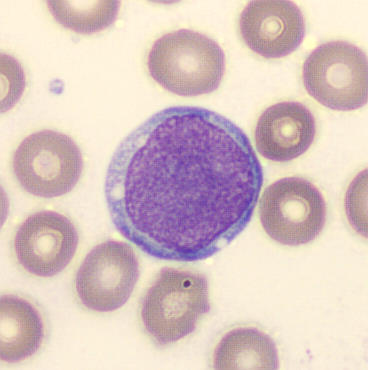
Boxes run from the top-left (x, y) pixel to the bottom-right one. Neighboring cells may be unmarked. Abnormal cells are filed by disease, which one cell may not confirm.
Microscope photo of a blood film.
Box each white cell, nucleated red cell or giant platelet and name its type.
Monoblast: (100, 100) to (265, 264)